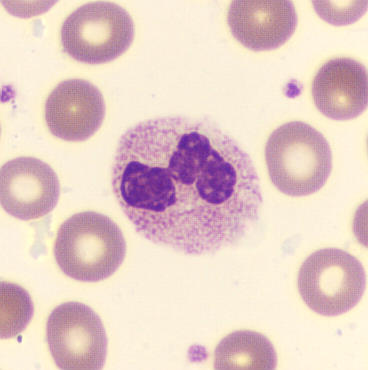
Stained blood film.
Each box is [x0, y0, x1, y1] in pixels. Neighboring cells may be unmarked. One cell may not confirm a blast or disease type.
Neutrophil: [109, 110, 263, 257]